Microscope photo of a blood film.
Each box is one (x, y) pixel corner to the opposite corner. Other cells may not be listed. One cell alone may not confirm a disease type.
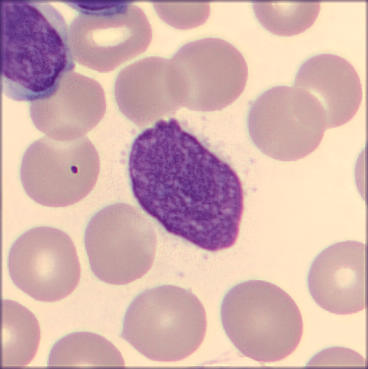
Lysed cell: (126, 116) to (245, 251)